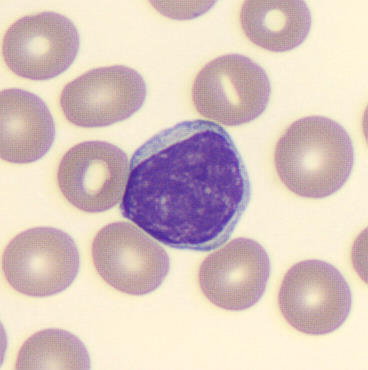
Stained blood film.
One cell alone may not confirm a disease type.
Cell type: chronic lymphocytic leukemia cell.